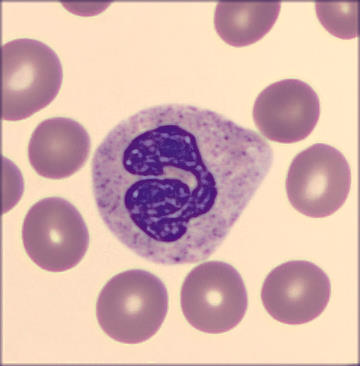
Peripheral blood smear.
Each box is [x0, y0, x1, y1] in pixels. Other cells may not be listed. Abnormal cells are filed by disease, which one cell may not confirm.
Neutrophil: [89, 102, 265, 267]